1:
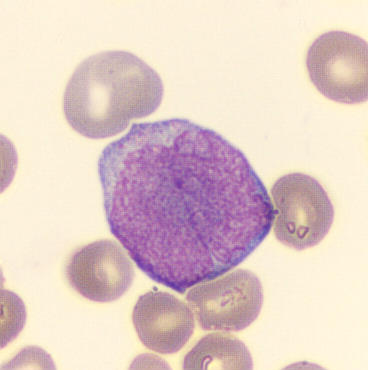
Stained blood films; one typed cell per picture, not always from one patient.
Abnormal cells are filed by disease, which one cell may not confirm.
Acute promyelocytic leukemia (AML-M3) cell.
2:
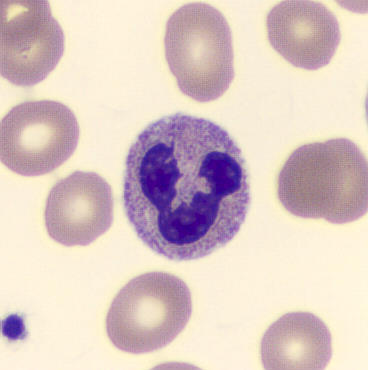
Neutrophil.